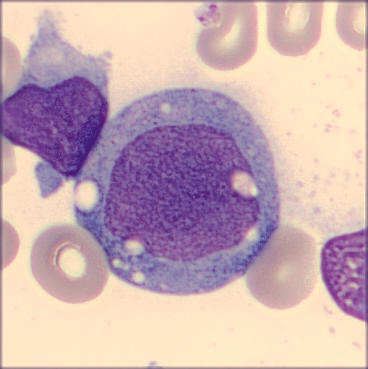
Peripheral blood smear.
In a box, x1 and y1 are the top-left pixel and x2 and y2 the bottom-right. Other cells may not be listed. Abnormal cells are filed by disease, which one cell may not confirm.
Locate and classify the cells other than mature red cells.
Lymphocyte: x1=6 y1=51 x2=93 y2=177
Monoblast: x1=76 y1=84 x2=281 y2=298